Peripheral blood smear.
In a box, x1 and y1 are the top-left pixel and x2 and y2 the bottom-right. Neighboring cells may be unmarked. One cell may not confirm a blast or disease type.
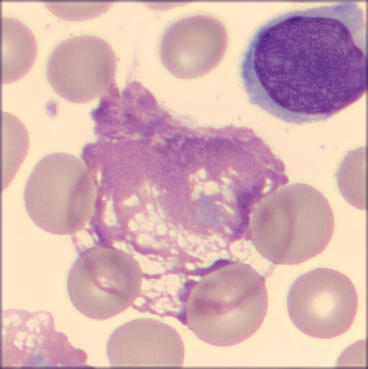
Lysed cell: x1=81 y1=68 x2=276 y2=305
Marginal zone lymphoma cell: x1=219 y1=10 x2=357 y2=121